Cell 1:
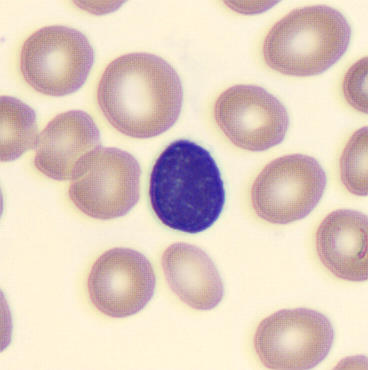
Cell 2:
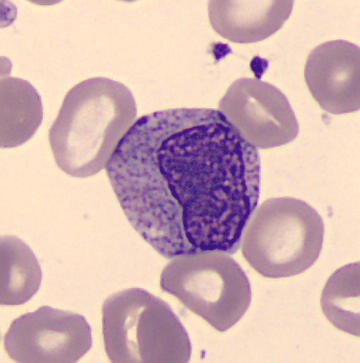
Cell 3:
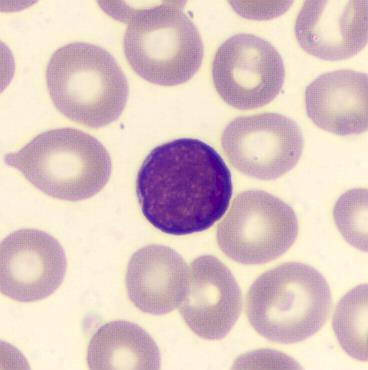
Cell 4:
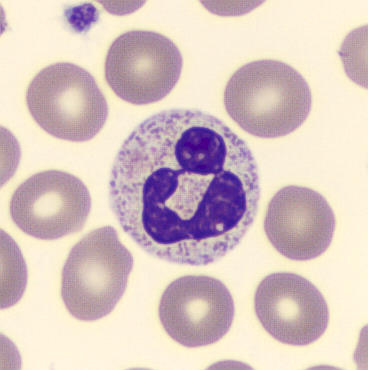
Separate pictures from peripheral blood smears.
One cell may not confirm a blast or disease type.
Cell 1: lymphoblast
Cell 2: myelocyte
Cell 3: lymphocyte
Cell 4: neutrophil